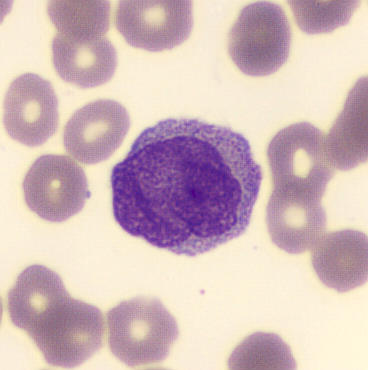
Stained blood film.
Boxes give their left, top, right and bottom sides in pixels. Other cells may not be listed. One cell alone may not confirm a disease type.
Acute promyelocytic leukemia (AML-M3) cell: left=107, top=115, right=263, bottom=260